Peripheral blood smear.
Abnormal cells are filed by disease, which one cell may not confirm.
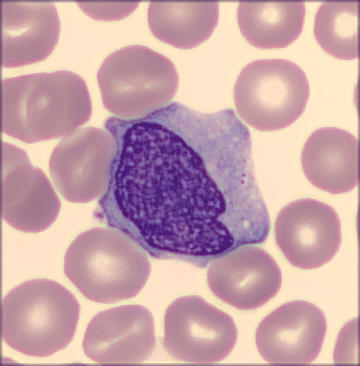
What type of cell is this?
The cell is a monocyte.